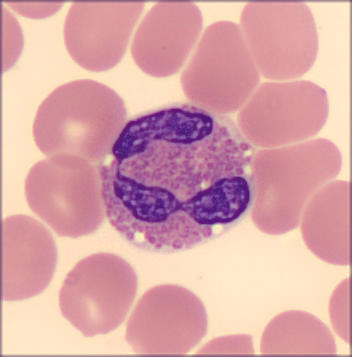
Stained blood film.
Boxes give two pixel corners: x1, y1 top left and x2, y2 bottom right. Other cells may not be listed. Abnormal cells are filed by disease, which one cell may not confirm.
Eosinophil: x1=101 y1=102 x2=252 y2=252